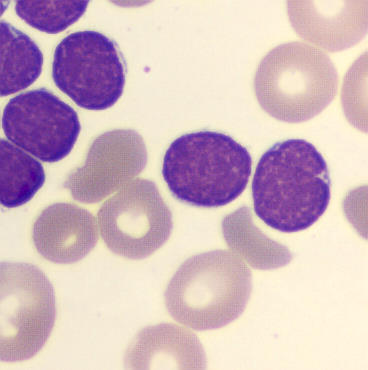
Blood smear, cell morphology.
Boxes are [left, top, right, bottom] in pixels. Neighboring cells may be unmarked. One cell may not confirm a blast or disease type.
4 cells are marked: follicular lymphoma cell (4).
[0, 71, 89, 156]: follicular lymphoma cell
[50, 29, 128, 109]: follicular lymphoma cell
[161, 127, 251, 209]: follicular lymphoma cell
[251, 135, 332, 231]: follicular lymphoma cell